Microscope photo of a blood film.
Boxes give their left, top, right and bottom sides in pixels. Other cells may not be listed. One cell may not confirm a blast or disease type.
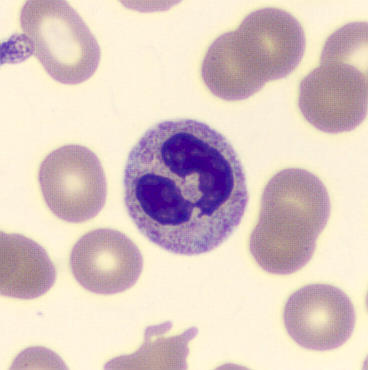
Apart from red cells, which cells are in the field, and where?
Neutrophil: left=121, top=116, right=252, bottom=259